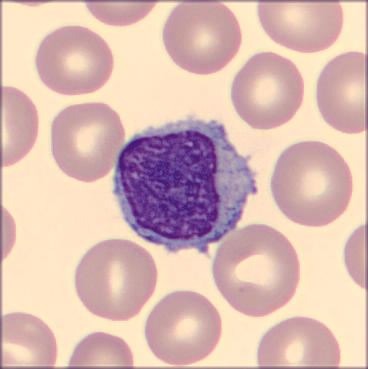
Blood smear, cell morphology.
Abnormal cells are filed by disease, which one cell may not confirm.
Marginal zone lymphoma cell.